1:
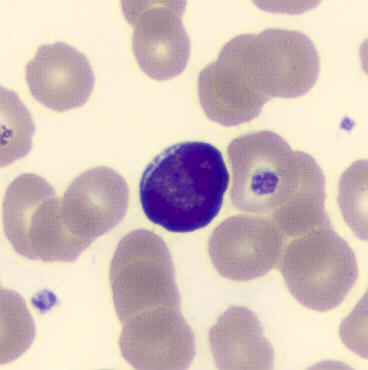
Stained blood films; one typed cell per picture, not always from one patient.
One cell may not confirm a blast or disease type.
Chronic lymphocytic leukemia cell.
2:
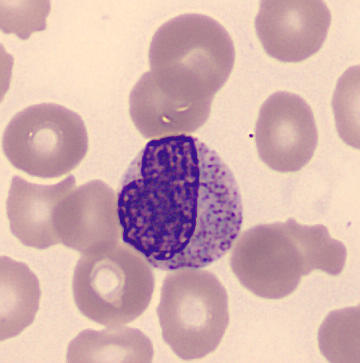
Metamyelocyte.